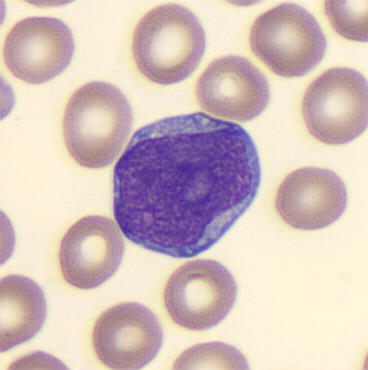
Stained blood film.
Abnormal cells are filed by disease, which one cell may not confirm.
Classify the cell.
This is a myeloblast.